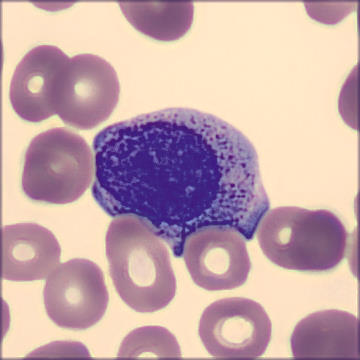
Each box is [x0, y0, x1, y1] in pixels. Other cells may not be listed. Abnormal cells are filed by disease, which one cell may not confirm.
Microscope photo of a blood film.
Acute promyelocytic leukemia (AML-M3) cell: [90, 103, 265, 255]